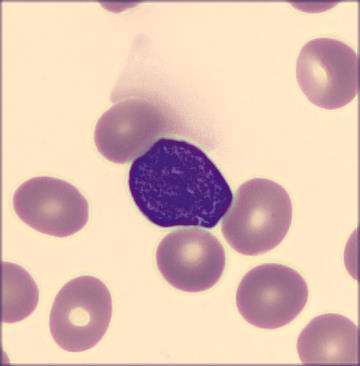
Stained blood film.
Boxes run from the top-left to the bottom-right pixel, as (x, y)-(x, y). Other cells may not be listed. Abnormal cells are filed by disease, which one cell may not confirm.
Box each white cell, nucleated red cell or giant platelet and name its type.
Follicular lymphoma cell: (123, 85)-(233, 228)